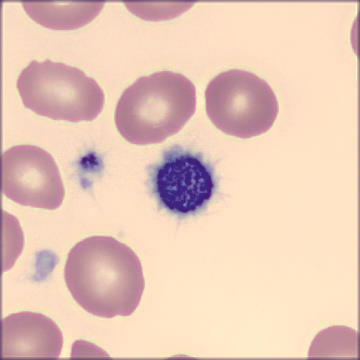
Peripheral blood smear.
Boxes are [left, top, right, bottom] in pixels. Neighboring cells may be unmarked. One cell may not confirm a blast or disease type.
Giant platelet: [149, 147, 218, 216]